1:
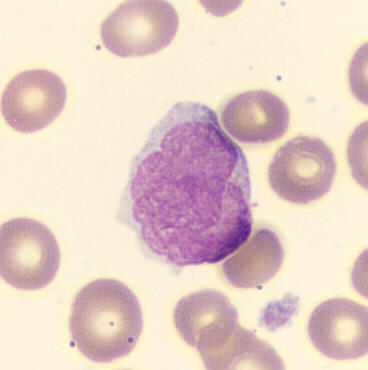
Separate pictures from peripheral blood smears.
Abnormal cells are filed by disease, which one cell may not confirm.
Acute promyelocytic leukemia (AML-M3) cell.
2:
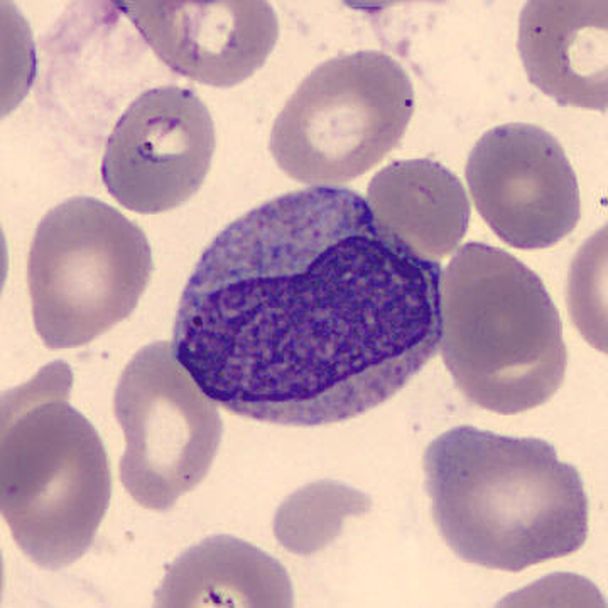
Metamyelocyte.
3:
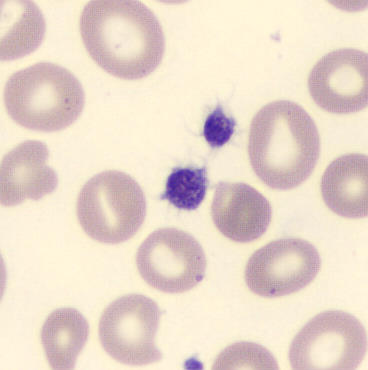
Giant platelet.
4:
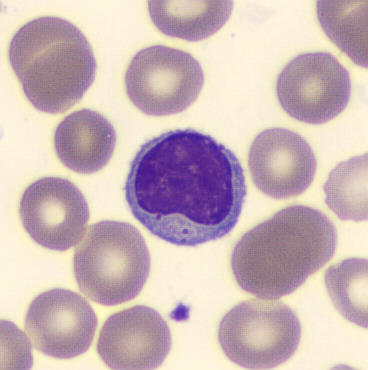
Large granular lymphocyte.
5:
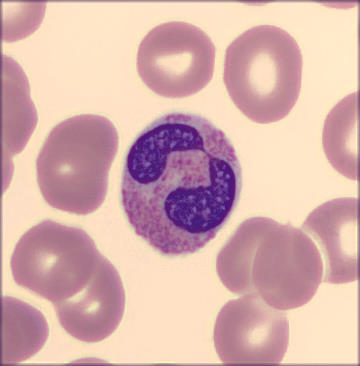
Eosinophil.
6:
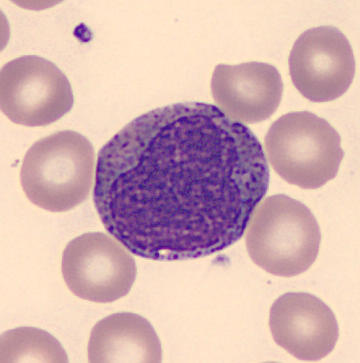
Promyelocyte.